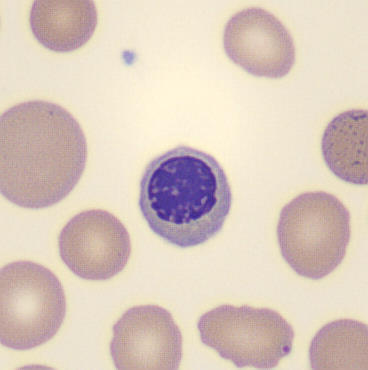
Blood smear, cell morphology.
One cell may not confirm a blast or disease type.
This is an erythroblast.